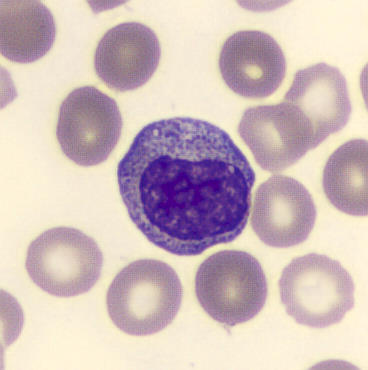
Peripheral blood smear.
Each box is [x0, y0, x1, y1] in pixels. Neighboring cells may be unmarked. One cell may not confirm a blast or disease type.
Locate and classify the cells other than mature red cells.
Myelocyte: [115, 114, 257, 260]